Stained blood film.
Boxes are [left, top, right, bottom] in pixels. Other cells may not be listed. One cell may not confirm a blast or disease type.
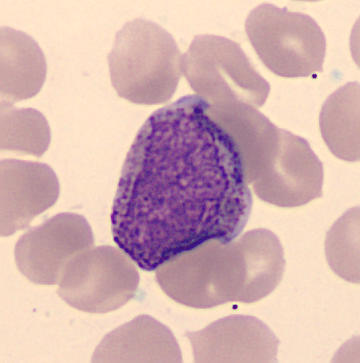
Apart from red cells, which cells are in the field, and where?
Myelocyte: [108, 98, 252, 271]